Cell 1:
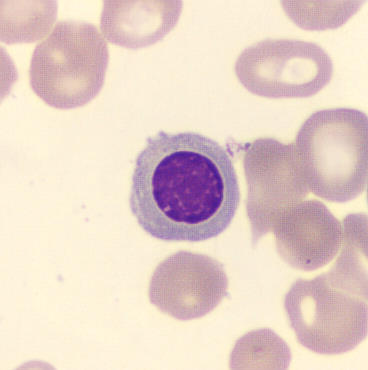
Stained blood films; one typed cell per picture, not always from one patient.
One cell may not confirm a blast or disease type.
Erythroblast.
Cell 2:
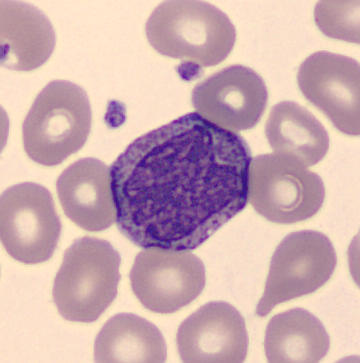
Myelocyte.
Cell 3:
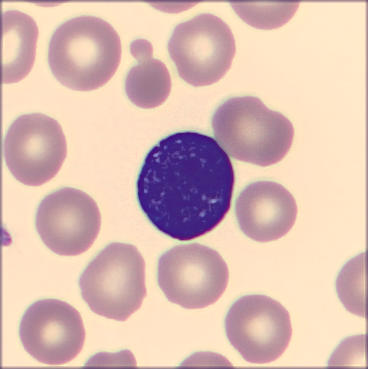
Lymphoblast.
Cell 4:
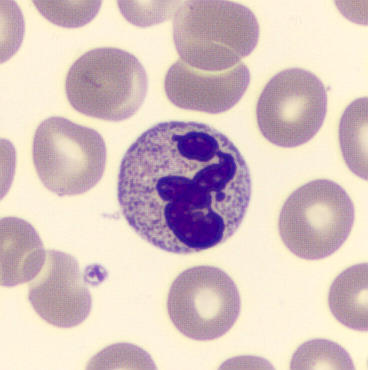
Neutrophil.
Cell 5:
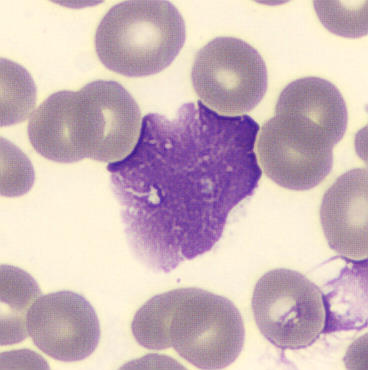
Lysed cell.
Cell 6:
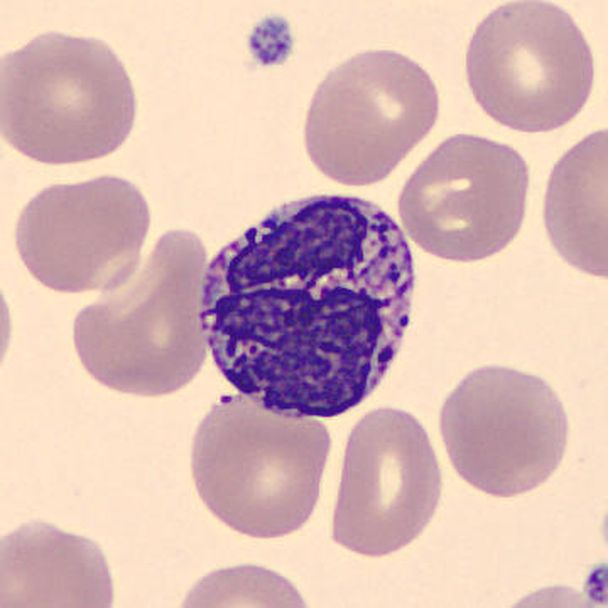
Basophil.
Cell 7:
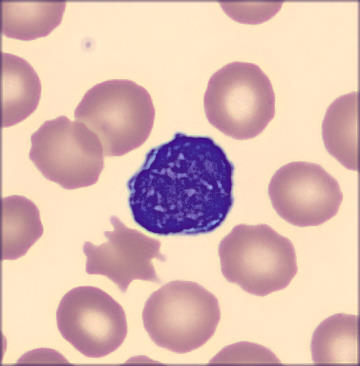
Follicular lymphoma cell.
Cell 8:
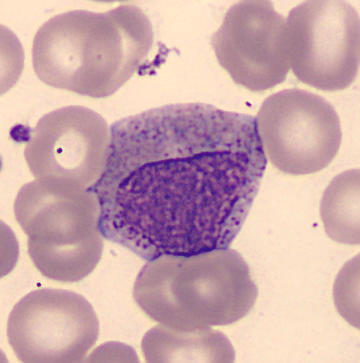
Myelocyte.